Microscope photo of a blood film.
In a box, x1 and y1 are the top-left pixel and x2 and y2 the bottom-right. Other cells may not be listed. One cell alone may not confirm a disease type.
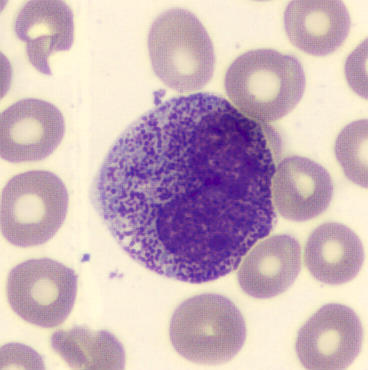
Metamyelocyte: x1=90 y1=89 x2=281 y2=287